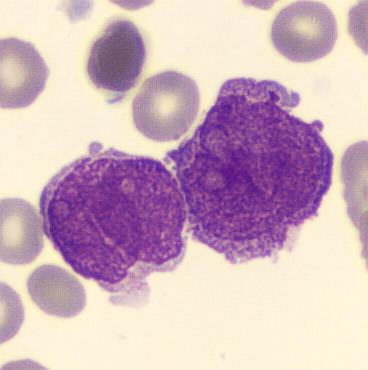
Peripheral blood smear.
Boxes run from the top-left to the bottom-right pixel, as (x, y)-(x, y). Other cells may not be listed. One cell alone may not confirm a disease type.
Acute promyelocytic leukemia (AML-M3) cell: (37, 142)-(188, 307)
Acute promyelocytic leukemia (AML-M3) cell: (172, 77)-(334, 264)